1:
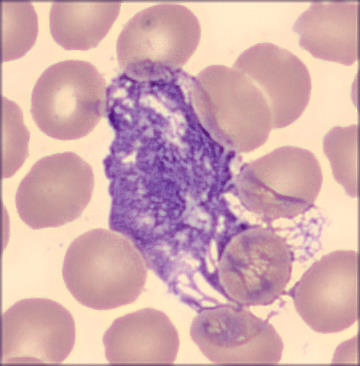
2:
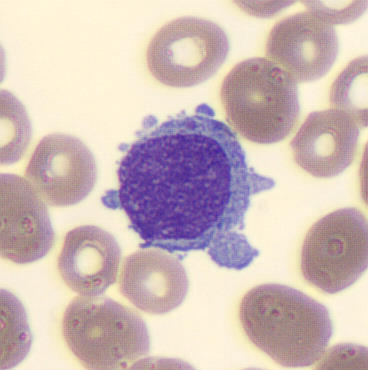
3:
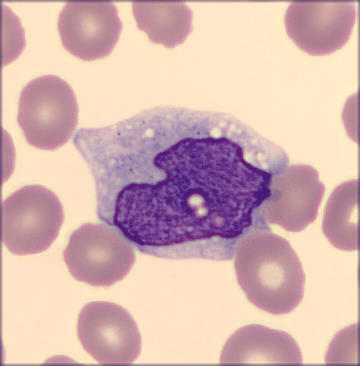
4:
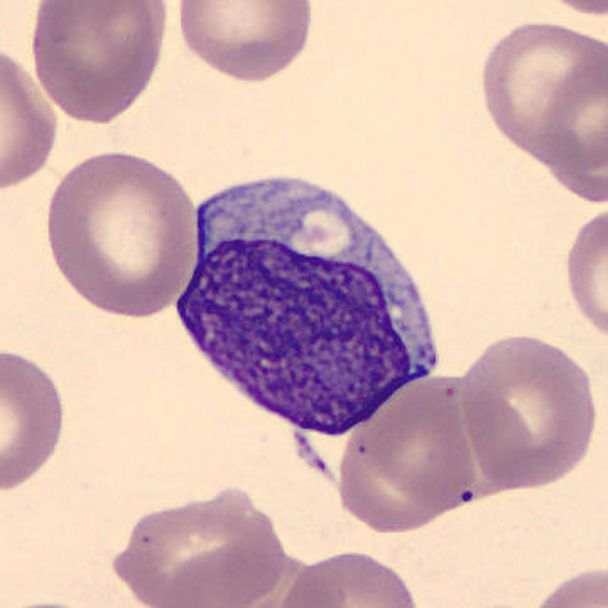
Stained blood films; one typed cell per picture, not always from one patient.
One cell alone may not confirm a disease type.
1: lysed cell
2: undifferentiated blast
3: monocyte
4: myeloblast